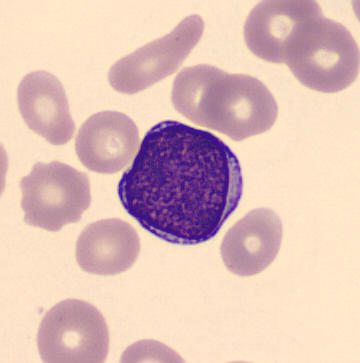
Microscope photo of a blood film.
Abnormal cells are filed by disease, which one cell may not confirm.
Cell type: lymphoblast.